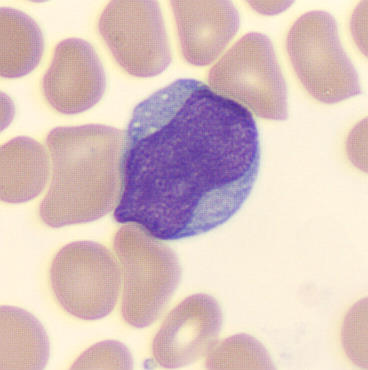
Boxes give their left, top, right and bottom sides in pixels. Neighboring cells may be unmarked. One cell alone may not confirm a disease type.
Stained blood film.
left=111, top=76, right=265, bottom=242: myeloblast